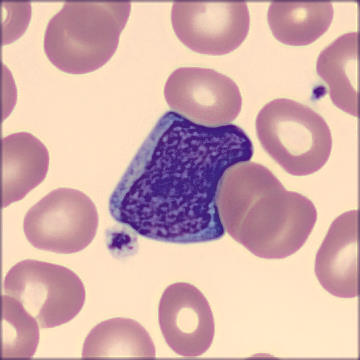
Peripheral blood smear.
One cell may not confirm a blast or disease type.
The cell is an undifferentiated blast.